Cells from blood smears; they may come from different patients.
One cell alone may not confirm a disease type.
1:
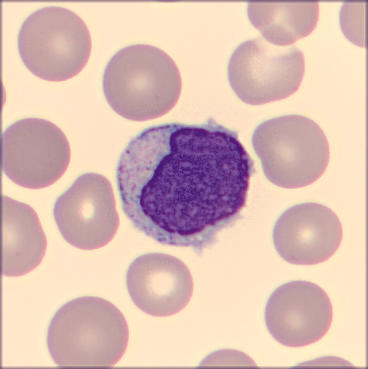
Large granular lymphocyte.
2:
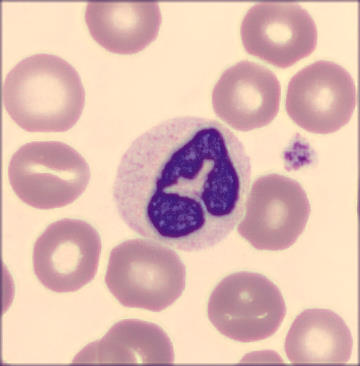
Neutrophil.